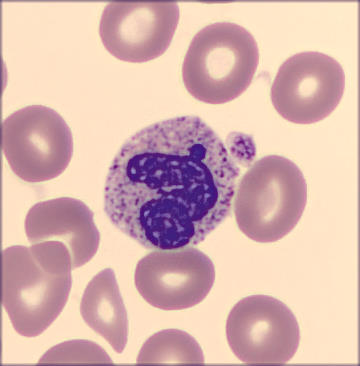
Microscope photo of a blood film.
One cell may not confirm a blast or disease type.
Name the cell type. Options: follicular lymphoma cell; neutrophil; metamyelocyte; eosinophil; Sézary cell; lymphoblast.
The cell is a neutrophil.